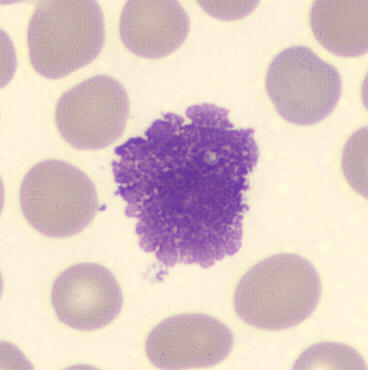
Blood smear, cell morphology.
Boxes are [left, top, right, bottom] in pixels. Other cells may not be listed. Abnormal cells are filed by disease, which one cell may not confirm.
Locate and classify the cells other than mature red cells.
Lysed cell: [109, 103, 261, 274]